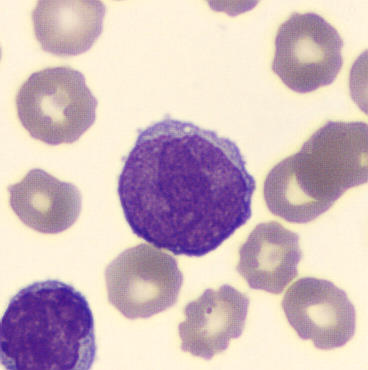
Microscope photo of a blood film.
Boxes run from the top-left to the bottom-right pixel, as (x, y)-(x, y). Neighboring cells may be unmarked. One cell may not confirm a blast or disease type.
Acute promyelocytic leukemia (AML-M3) cell: (114, 116)-(257, 260)